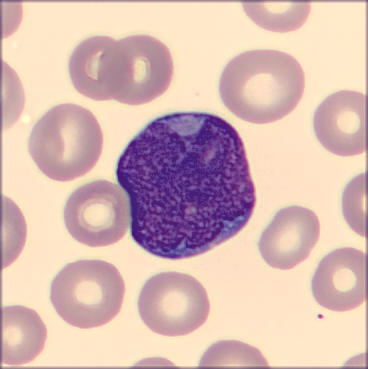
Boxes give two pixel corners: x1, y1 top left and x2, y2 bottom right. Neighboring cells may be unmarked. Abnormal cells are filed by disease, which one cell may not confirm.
Microscope photo of a blood film.
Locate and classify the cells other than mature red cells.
Lymphoblast: x1=114 y1=109 x2=258 y2=260